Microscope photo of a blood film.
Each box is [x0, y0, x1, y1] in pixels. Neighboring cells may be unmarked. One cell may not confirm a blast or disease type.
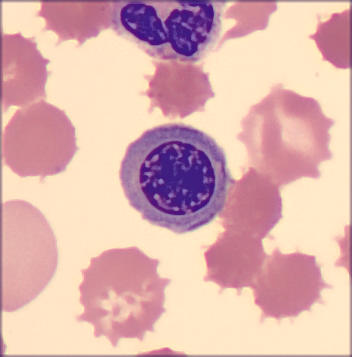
Neutrophil: [119, 0, 200, 60]
Erythroblast: [120, 119, 231, 235]